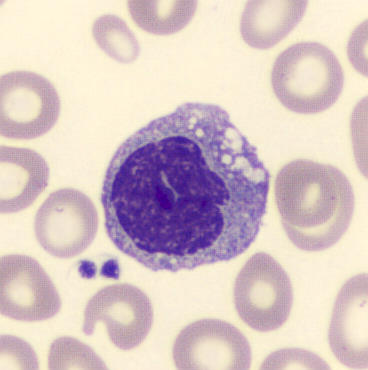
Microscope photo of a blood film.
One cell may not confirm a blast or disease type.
Monocyte.